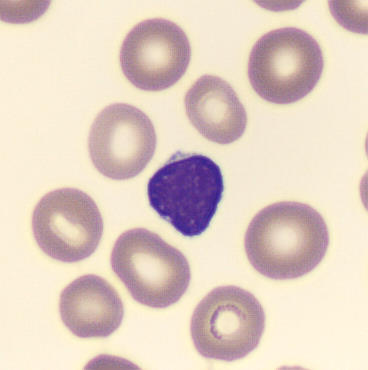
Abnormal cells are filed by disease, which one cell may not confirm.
Microscope photo of a blood film.
The cell is a follicular lymphoma cell.